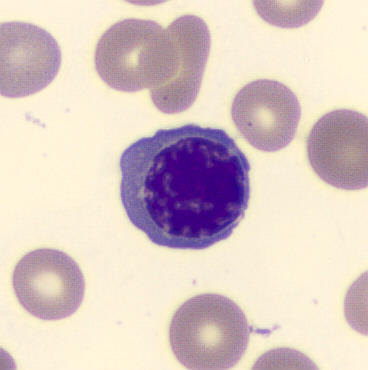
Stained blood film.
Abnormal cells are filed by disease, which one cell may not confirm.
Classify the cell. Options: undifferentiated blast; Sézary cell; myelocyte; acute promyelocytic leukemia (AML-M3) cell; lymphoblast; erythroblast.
Erythroblast.